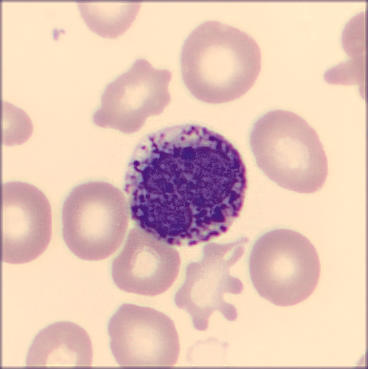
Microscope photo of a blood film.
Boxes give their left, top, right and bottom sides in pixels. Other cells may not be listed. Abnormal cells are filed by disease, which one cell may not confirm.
left=123, top=122, right=249, bottom=247: basophil